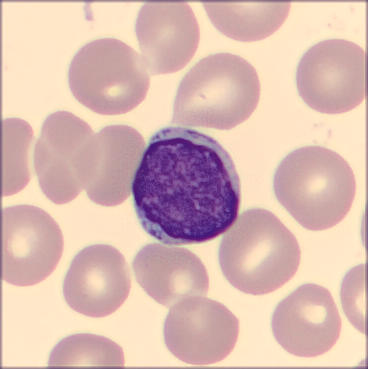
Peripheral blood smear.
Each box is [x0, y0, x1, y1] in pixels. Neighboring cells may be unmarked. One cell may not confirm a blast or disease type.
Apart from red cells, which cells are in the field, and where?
Chronic lymphocytic leukemia cell: [130, 125, 241, 245]